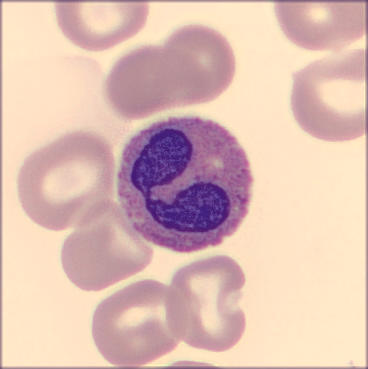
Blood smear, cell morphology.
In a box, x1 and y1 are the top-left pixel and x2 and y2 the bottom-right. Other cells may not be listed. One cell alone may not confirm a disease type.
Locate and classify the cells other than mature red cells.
Eosinophil: x1=116 y1=114 x2=253 y2=256